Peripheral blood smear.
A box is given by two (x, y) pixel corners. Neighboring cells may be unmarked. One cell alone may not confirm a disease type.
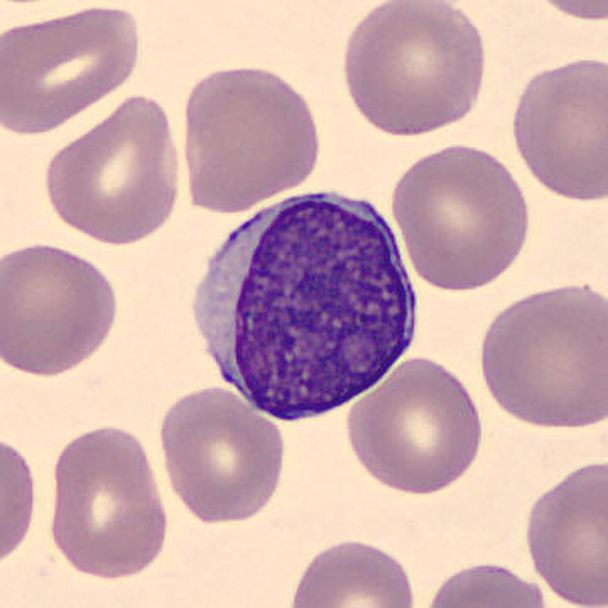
Marginal zone lymphoma cell: (194, 191)-(420, 423)